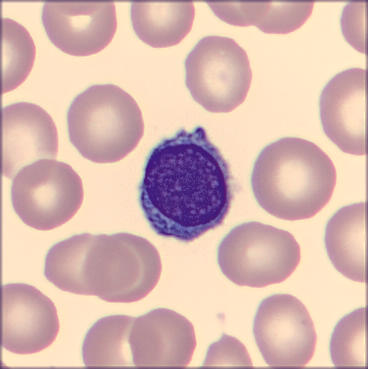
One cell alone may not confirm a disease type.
Microscope photo of a blood film.
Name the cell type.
The cell is a lymphocyte.